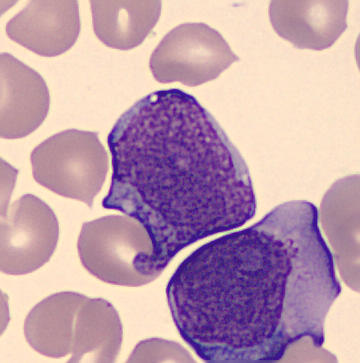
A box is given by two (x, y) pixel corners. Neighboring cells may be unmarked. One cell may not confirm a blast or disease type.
Peripheral blood smear.
(102, 87)-(254, 264): myeloblast
(164, 209)-(336, 362): myeloblast